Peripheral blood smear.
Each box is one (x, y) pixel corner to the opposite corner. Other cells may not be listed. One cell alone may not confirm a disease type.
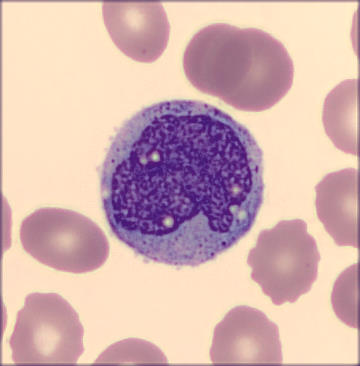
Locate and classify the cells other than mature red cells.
Monocyte: (97, 97) to (267, 270)